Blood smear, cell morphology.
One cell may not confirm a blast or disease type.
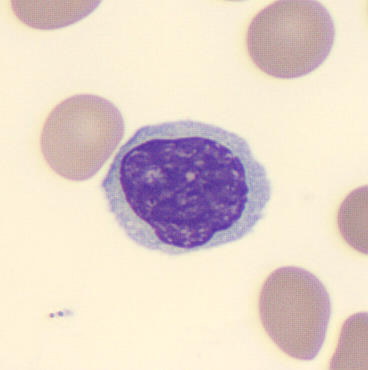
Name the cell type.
The cell is a chronic lymphocytic leukemia cell.